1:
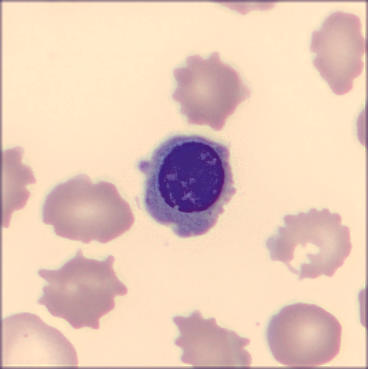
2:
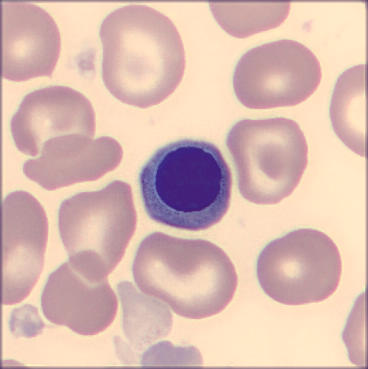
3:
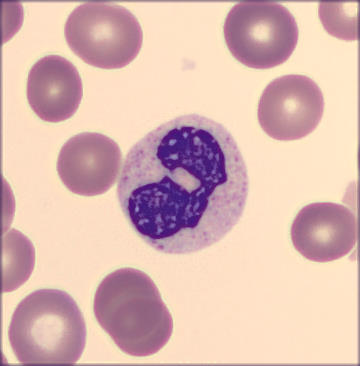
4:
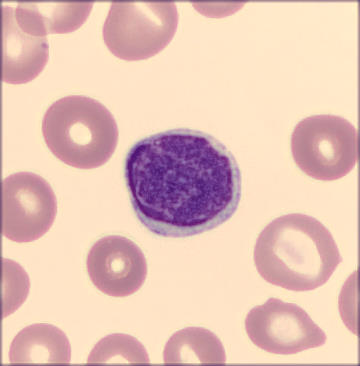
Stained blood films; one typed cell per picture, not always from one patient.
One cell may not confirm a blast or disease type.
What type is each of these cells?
1: erythroblast
2: erythroblast
3: neutrophil
4: chronic lymphocytic leukemia cell